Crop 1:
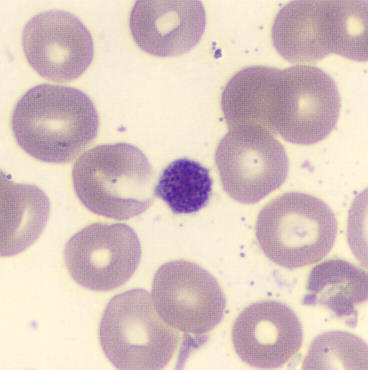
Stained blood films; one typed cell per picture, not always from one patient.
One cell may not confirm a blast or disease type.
Giant platelet.
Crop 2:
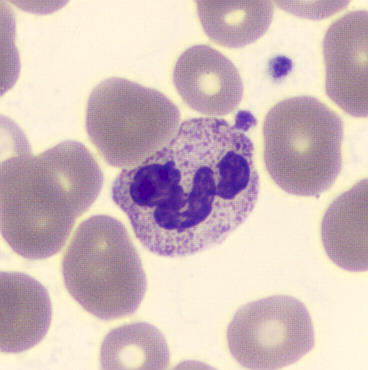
Neutrophil.
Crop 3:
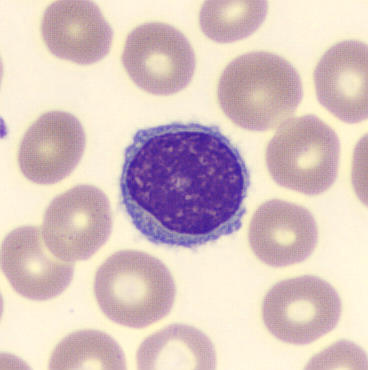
Marginal zone lymphoma cell.
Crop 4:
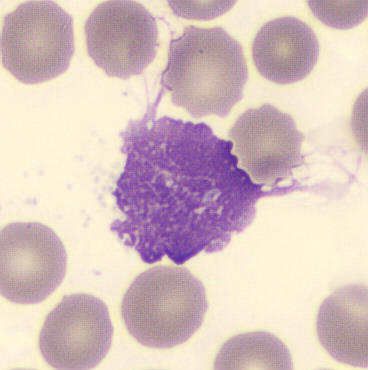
Lysed cell.